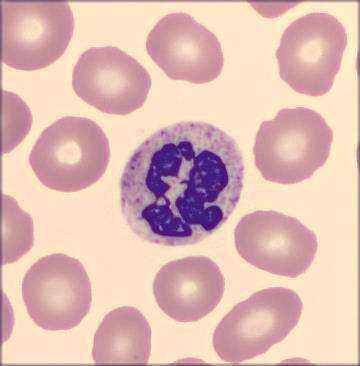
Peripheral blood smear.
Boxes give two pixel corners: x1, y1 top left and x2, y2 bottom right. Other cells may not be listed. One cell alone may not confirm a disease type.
Neutrophil: x1=118 y1=119 x2=245 y2=248